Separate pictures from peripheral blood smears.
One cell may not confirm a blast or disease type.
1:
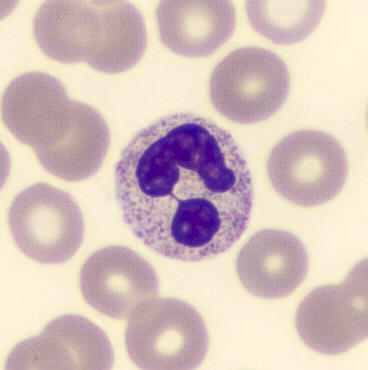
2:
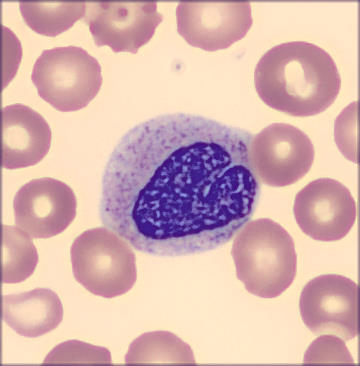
1: neutrophil
2: metamyelocyte